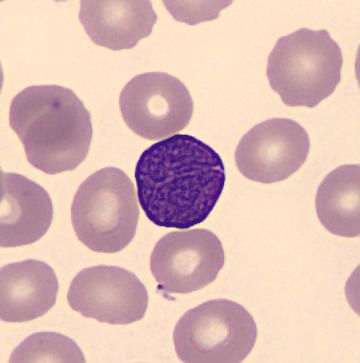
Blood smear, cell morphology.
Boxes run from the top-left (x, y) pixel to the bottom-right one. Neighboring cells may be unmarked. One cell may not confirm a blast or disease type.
(132, 132) to (226, 229): follicular lymphoma cell